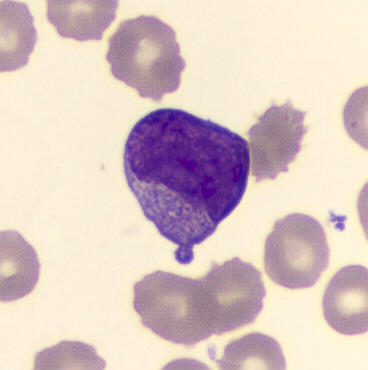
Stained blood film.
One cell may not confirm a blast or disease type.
Classified as an acute promyelocytic leukemia (AML-M3) cell.